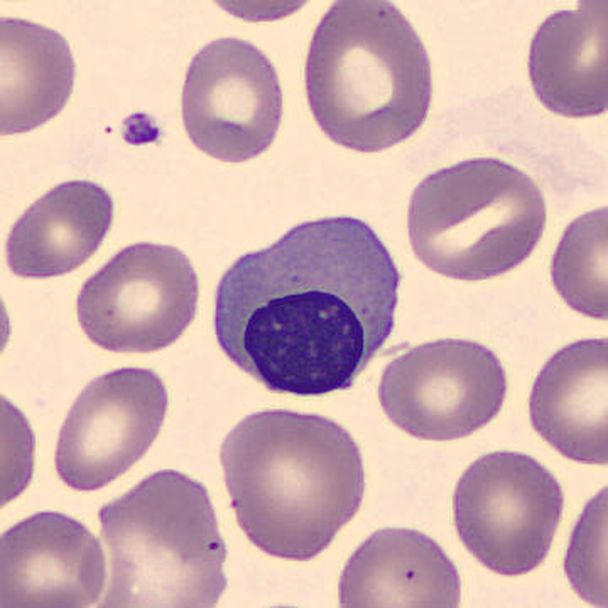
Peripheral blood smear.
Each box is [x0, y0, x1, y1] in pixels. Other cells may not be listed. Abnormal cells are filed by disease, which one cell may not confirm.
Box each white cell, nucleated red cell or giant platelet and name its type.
Erythroblast: [213, 214, 401, 398]